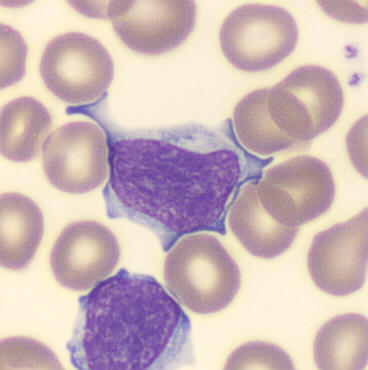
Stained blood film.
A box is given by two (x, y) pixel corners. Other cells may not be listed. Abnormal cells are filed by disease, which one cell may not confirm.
(103, 118)-(246, 252): hyperbasophilic/activated lymphocyte